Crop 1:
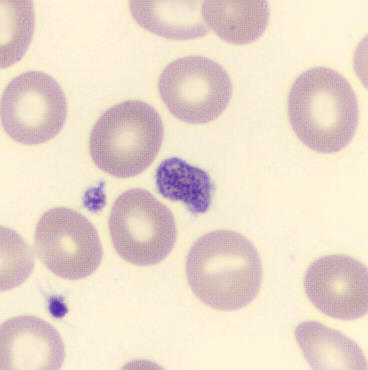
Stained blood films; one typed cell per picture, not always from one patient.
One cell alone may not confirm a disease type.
Giant platelet.
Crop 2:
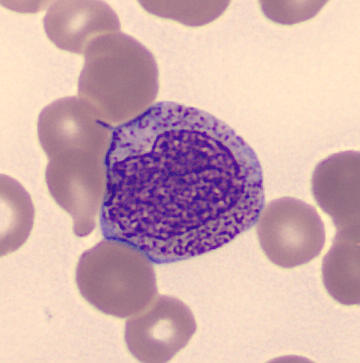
Promyelocyte.
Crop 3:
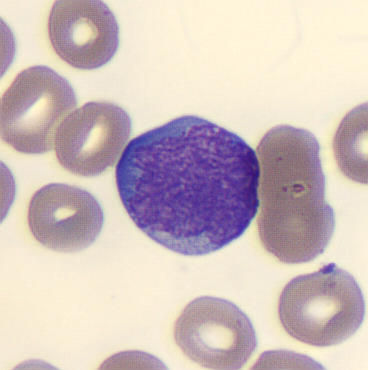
Myeloblast.
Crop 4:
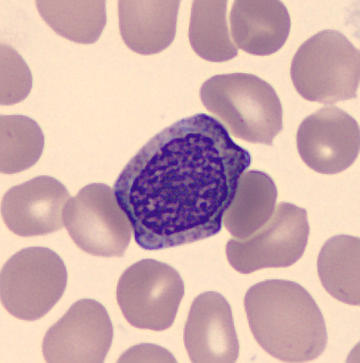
Myelocyte.